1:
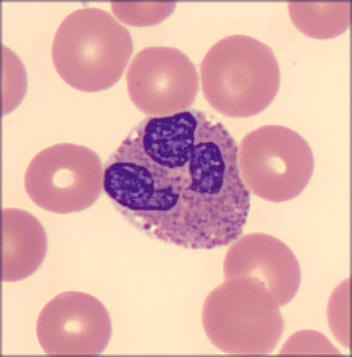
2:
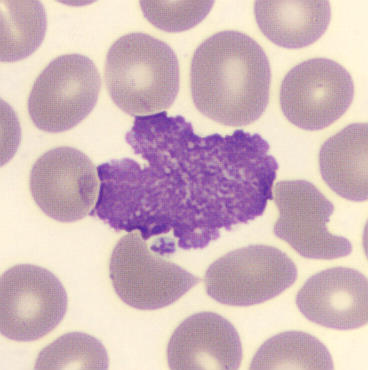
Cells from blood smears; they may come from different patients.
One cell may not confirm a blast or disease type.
1: eosinophil
2: lysed cell